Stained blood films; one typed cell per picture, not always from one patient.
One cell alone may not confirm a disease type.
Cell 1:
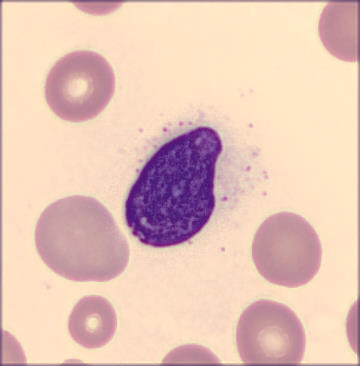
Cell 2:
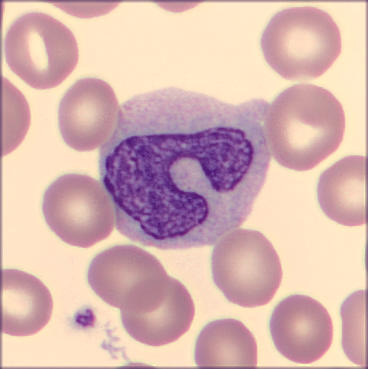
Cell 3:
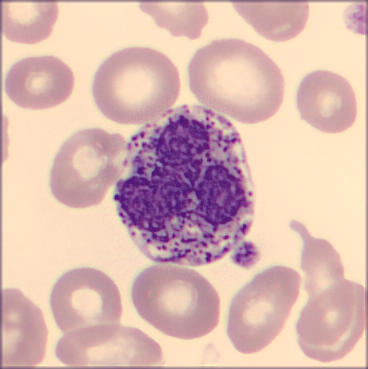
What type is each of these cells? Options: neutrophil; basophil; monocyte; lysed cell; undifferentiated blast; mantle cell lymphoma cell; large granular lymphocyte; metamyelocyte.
Cell 1: lysed cell
Cell 2: monocyte
Cell 3: basophil